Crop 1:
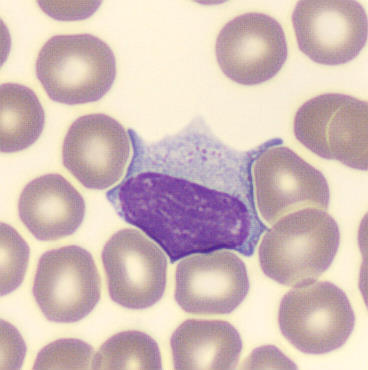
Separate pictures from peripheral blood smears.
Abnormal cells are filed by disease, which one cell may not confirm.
Large granular lymphocyte.
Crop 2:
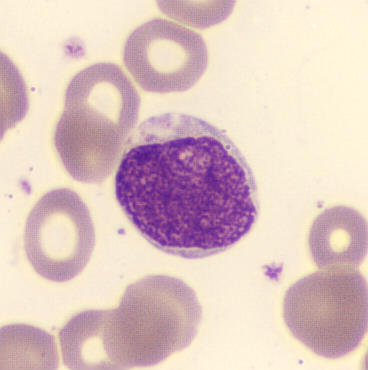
Myeloblast.
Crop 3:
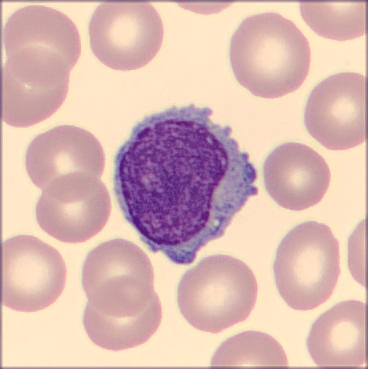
Hyperbasophilic/activated lymphocyte.
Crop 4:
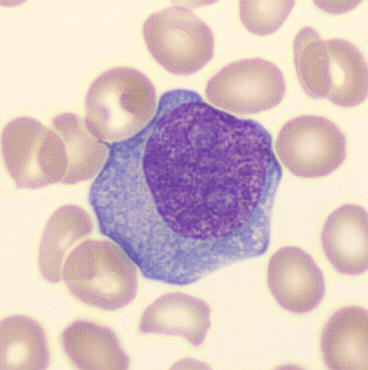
Monoblast.